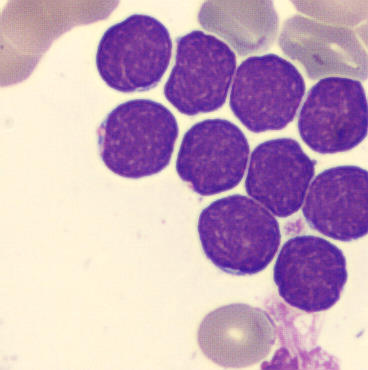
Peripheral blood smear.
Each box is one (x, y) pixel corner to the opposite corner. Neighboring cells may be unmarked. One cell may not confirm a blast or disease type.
7 cells are marked: follicular lymphoma cell (7).
Follicular lymphoma cell: (94, 14) to (174, 92)
Follicular lymphoma cell: (94, 97) to (179, 180)
Follicular lymphoma cell: (165, 29) to (237, 115)
Follicular lymphoma cell: (175, 116) to (250, 197)
Follicular lymphoma cell: (231, 52) to (306, 132)
Follicular lymphoma cell: (245, 137) to (314, 216)
Follicular lymphoma cell: (270, 230) to (347, 315)